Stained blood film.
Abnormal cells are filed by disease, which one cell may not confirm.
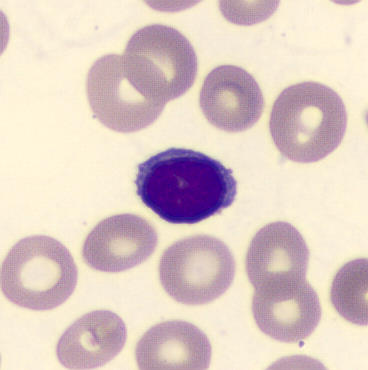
This is a lymphocyte.